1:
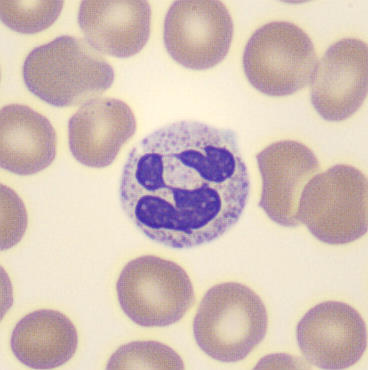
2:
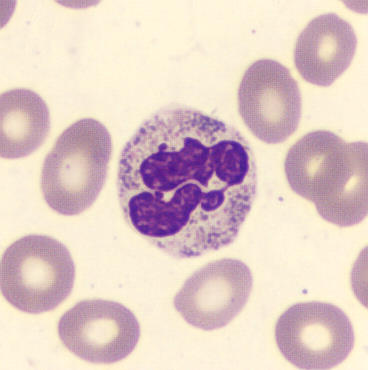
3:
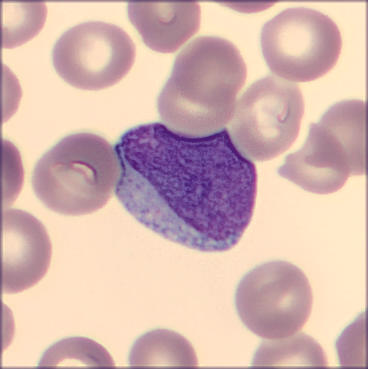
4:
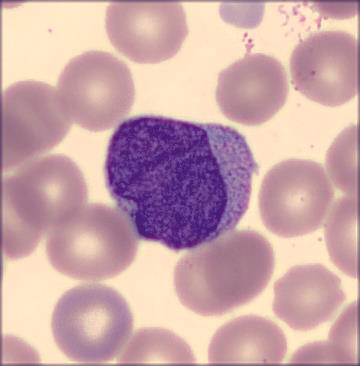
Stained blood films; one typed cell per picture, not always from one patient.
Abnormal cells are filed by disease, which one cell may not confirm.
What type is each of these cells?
1: neutrophil
2: neutrophil
3: myeloblast
4: acute promyelocytic leukemia (AML-M3) cell